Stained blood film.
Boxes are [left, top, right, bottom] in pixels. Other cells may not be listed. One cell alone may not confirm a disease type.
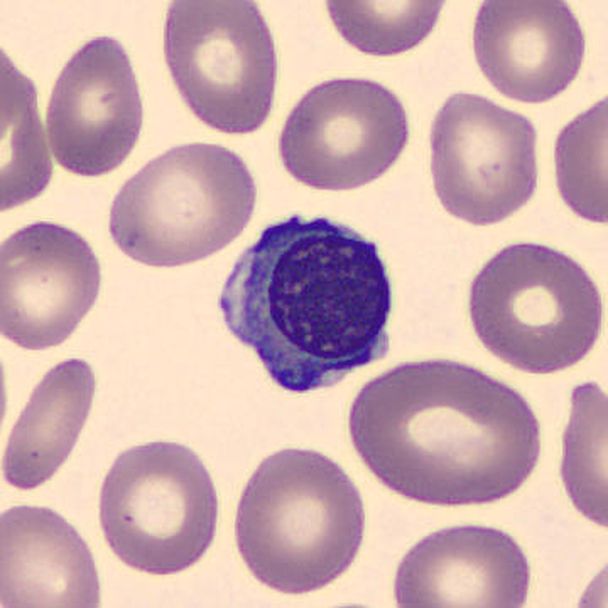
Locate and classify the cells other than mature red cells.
Erythroblast: [222, 209, 395, 394]